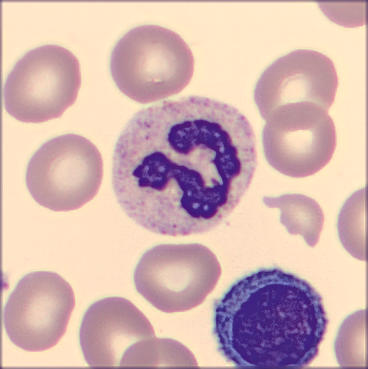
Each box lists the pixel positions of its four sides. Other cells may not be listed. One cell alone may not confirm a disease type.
Microscope photo of a blood film.
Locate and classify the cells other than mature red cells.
Neutrophil: left=110, top=94, right=257, bottom=241
Lymphocyte: left=211, top=265, right=329, bottom=369